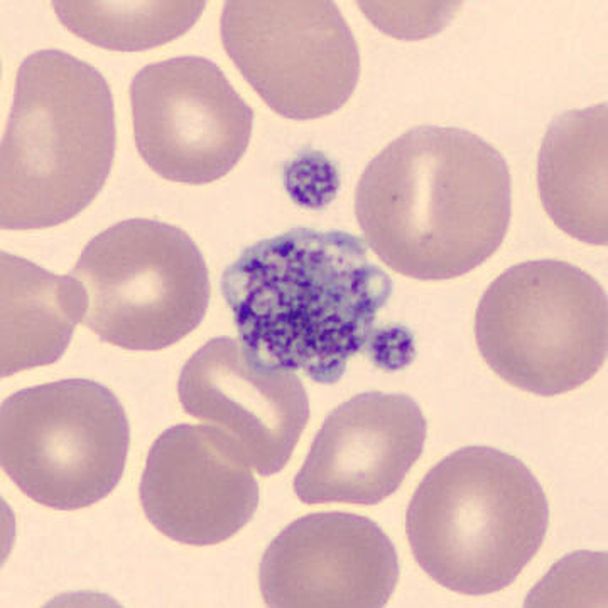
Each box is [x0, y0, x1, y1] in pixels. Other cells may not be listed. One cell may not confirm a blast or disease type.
Blood smear, cell morphology.
Giant platelet: [220, 223, 391, 384]